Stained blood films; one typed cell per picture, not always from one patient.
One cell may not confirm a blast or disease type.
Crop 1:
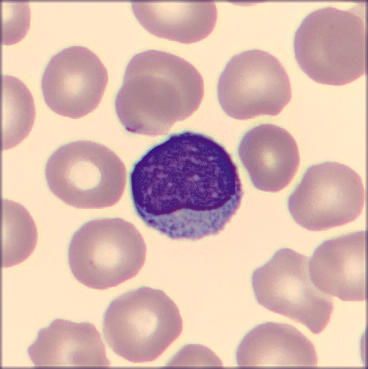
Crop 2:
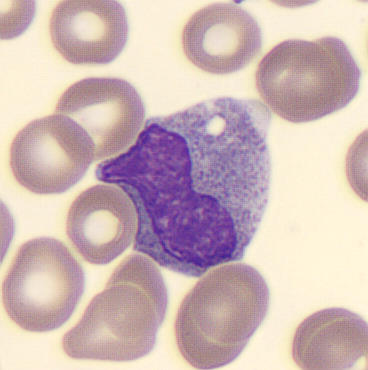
Crop 1: lymphocyte
Crop 2: metamyelocyte